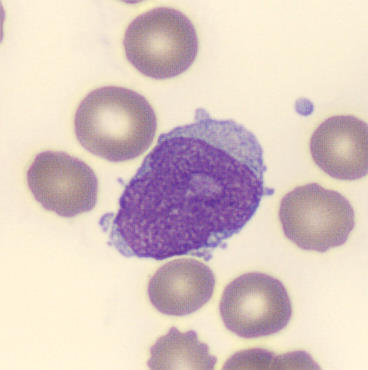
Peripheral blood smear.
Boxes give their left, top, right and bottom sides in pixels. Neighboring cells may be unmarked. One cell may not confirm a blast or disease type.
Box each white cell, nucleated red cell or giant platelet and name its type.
Undifferentiated blast: left=103, top=111, right=268, bottom=264